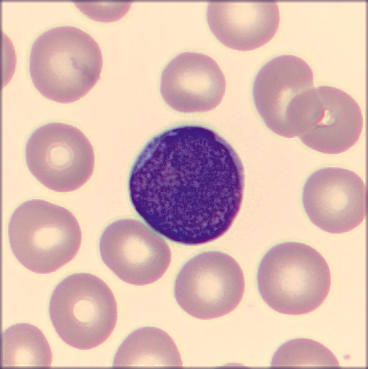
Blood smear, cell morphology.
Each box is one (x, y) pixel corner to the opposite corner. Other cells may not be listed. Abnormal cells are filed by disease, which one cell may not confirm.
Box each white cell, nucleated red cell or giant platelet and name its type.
Lymphoblast: (126, 122) to (245, 246)